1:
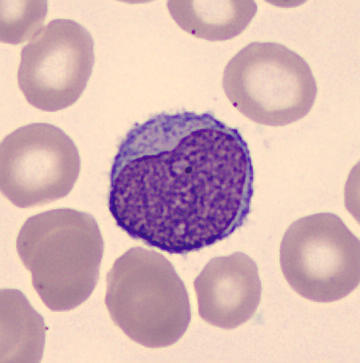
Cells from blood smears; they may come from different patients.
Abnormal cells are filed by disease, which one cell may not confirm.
Mantle cell lymphoma cell.
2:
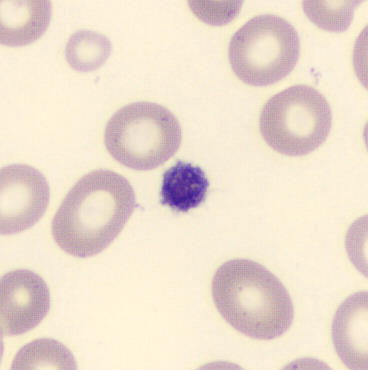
Giant platelet.